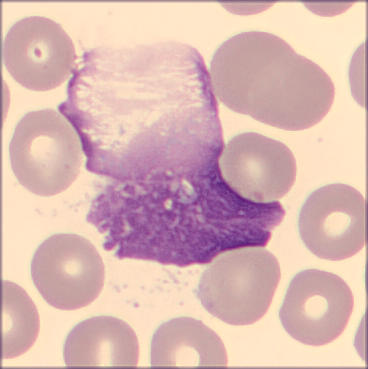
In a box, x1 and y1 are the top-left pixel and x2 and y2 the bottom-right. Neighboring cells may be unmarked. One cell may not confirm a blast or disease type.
Microscope photo of a blood film.
Lysed cell: x1=62 y1=26 x2=285 y2=260